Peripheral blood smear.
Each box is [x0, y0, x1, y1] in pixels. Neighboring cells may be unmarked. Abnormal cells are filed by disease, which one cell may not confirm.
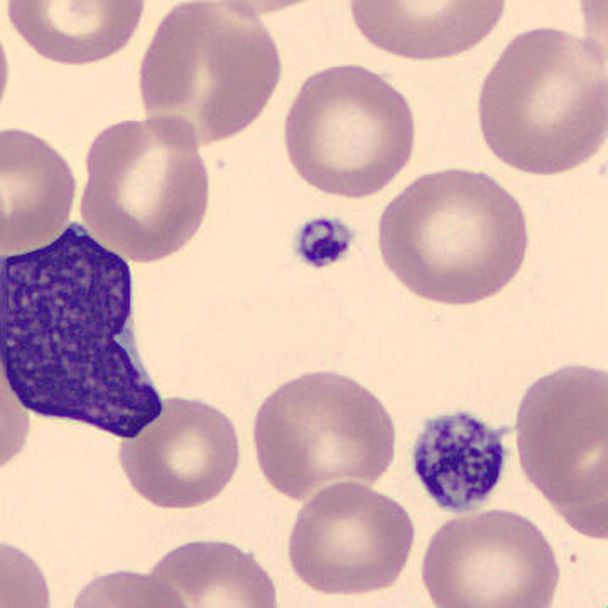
Giant platelet: [414, 397, 490, 509]